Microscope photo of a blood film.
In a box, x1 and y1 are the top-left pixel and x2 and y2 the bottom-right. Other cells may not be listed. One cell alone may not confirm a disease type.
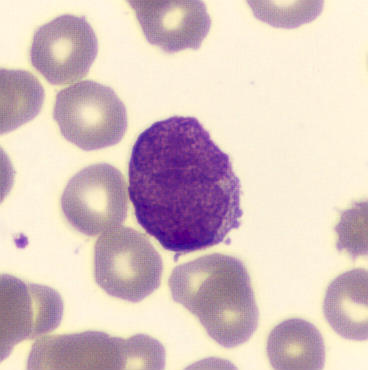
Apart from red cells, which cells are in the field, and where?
Acute promyelocytic leukemia (AML-M3) cell: x1=126 y1=112 x2=244 y2=253